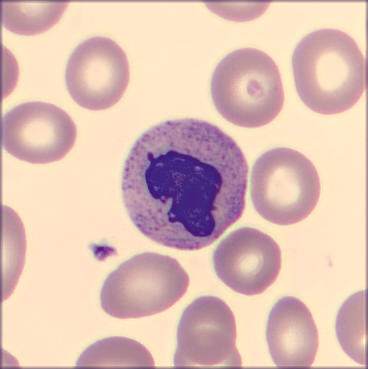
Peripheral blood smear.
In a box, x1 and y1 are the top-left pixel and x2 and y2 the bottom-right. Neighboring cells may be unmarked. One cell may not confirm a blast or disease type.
x1=119 y1=117 x2=249 y2=250: neutrophil